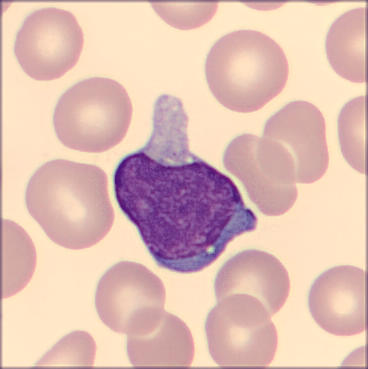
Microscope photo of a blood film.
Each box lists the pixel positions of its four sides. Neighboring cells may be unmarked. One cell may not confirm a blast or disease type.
Hyperbasophilic/activated lymphocyte: left=110, top=77, right=255, bottom=220